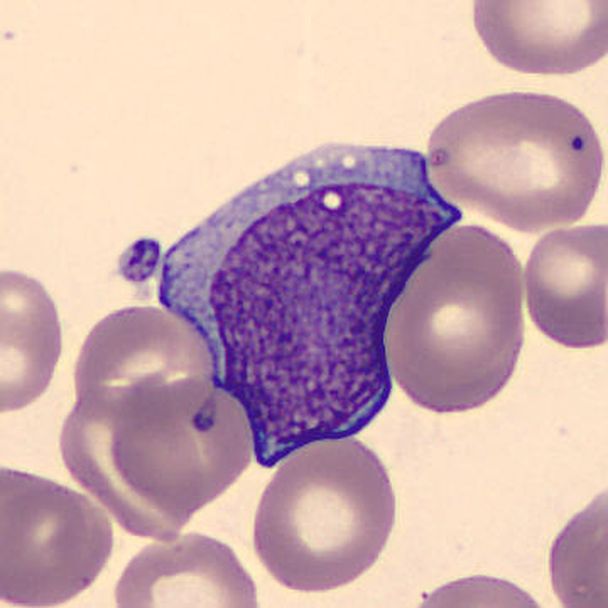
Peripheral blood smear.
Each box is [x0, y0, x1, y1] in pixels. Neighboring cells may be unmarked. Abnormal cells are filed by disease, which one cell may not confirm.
Myeloblast: [164, 144, 453, 467]